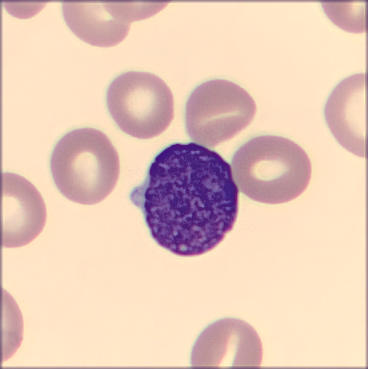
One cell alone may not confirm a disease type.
Blood smear, cell morphology.
Lymphoblast.